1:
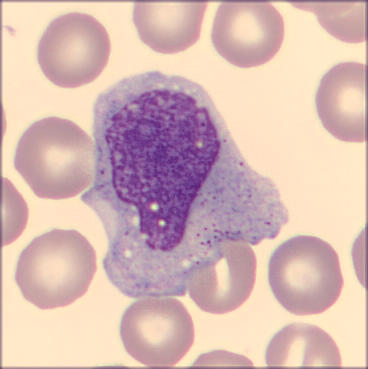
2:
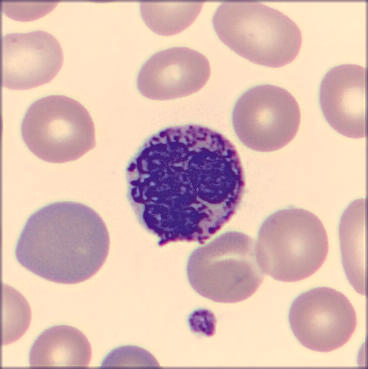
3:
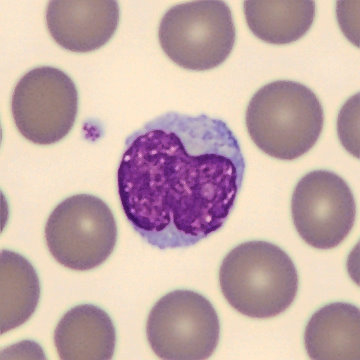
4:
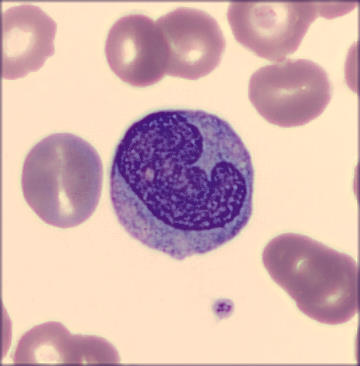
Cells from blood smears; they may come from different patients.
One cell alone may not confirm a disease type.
1: monocyte
2: basophil
3: follicular lymphoma cell
4: monocyte